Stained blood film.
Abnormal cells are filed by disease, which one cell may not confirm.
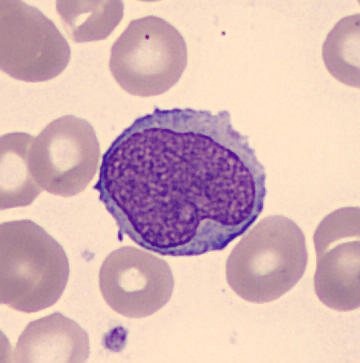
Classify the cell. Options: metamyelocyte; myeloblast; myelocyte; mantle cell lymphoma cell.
Mantle cell lymphoma cell.